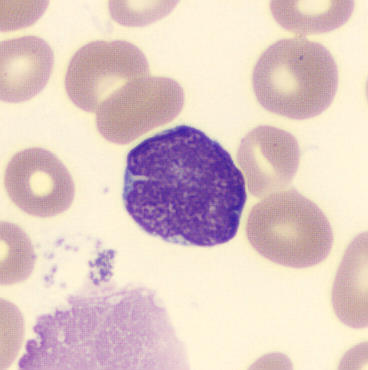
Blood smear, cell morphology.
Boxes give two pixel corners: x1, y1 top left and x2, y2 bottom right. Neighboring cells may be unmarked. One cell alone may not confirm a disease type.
Mantle cell lymphoma cell: x1=120 y1=123 x2=248 y2=251